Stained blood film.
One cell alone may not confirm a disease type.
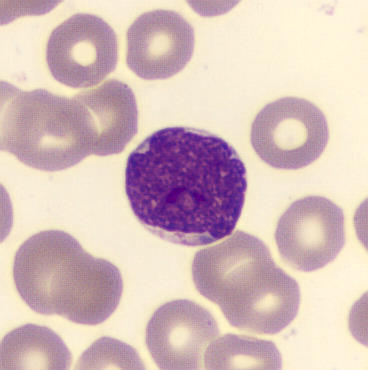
Myeloblast or undifferentiated blast (labeled differently on repeated readings).